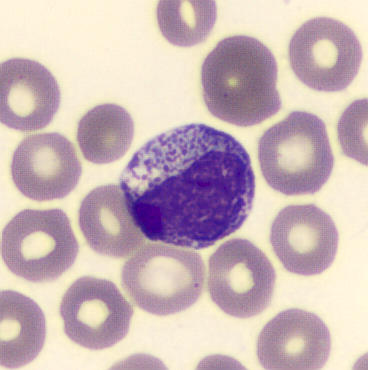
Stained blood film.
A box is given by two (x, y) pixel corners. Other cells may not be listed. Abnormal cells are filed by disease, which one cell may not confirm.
Myelocyte: (119, 119)-(259, 251)